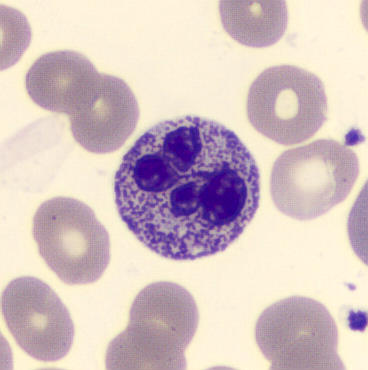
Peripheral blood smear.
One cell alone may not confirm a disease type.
Neutrophil.